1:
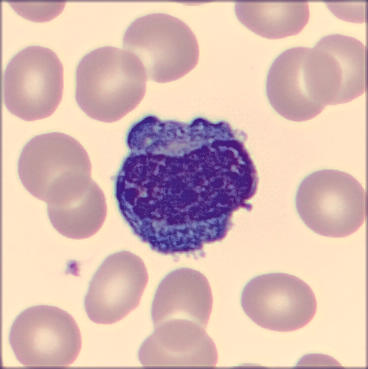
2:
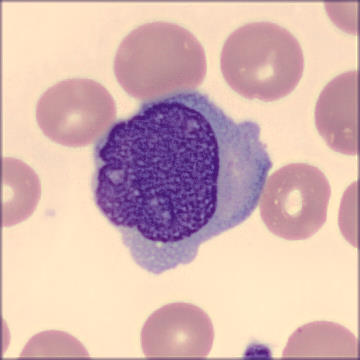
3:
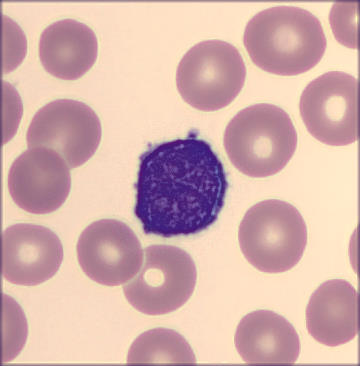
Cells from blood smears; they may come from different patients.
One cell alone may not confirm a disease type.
1: hyperbasophilic/activated lymphocyte
2: undifferentiated blast
3: lymphocyte